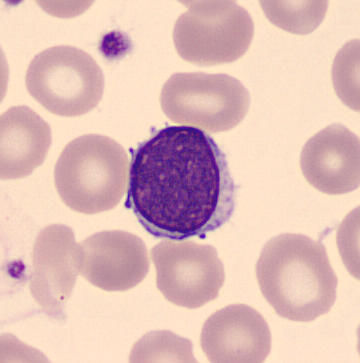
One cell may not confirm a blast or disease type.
Microscope photo of a blood film.
Cell type: marginal zone lymphoma cell.